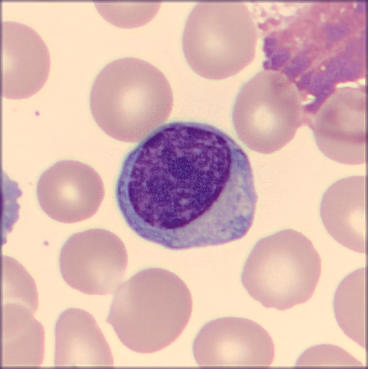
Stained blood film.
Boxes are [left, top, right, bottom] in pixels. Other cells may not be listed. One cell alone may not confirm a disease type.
Hyperbasophilic/activated lymphocyte: [114, 118, 258, 252]
Lysed cell: [257, 7, 368, 106]